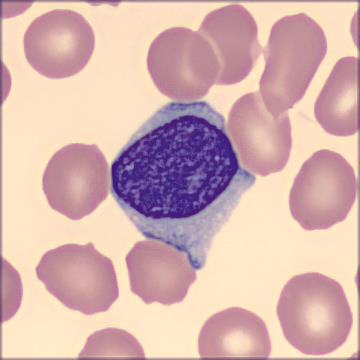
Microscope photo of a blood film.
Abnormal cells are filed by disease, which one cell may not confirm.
Chronic lymphocytic leukemia cell.